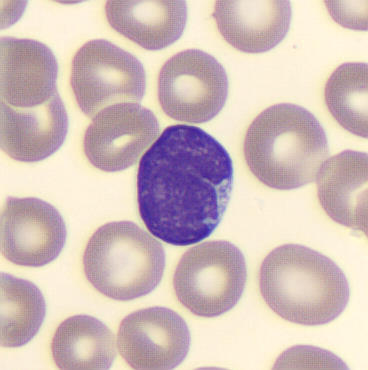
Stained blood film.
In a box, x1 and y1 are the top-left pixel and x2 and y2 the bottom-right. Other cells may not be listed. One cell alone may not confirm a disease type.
Follicular lymphoma cell: x1=133 y1=122 x2=238 y2=248